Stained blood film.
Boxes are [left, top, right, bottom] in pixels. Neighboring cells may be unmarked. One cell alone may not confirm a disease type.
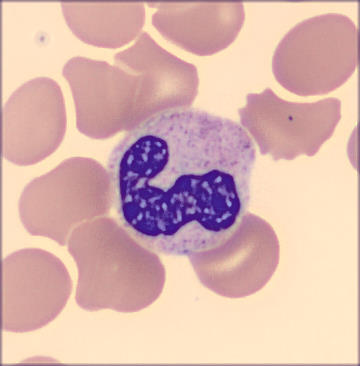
Neutrophil: [109, 105, 255, 258]